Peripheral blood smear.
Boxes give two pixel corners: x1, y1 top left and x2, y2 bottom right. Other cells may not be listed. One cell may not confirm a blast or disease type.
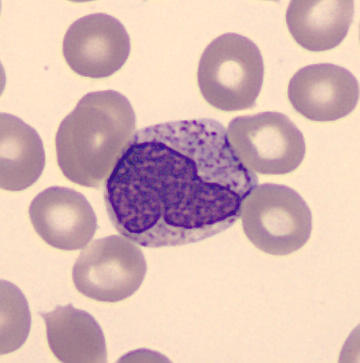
Metamyelocyte: x1=101 y1=116 x2=253 y2=250